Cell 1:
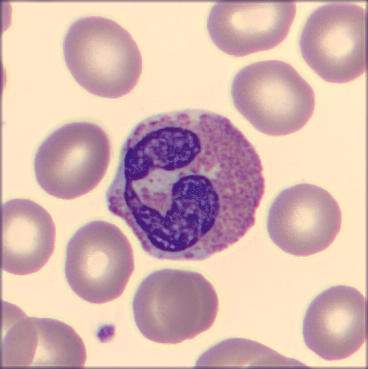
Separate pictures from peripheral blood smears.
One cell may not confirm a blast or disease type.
Eosinophil.
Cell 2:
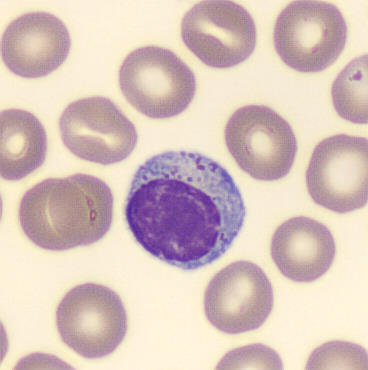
Large granular lymphocyte.
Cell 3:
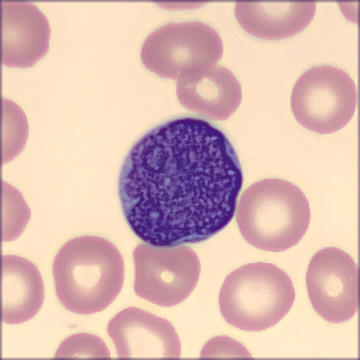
Undifferentiated blast.
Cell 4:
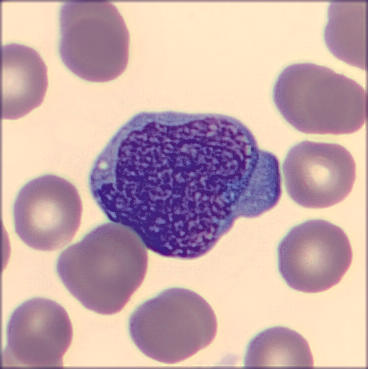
Lymphoblast.
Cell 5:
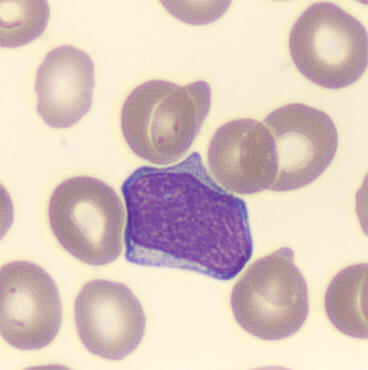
Undifferentiated blast.
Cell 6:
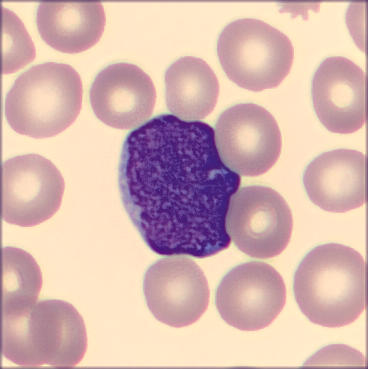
Lymphoblast.
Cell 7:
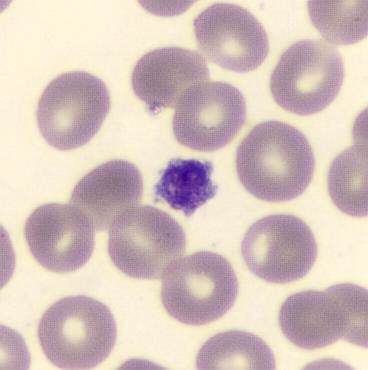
Giant platelet.
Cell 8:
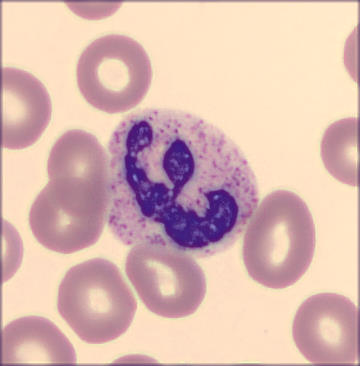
Neutrophil.